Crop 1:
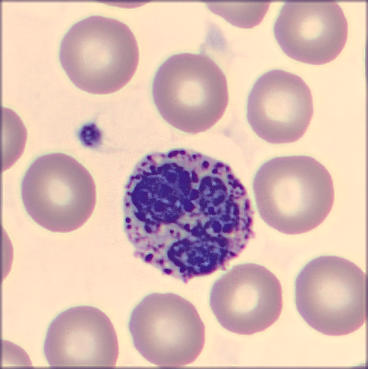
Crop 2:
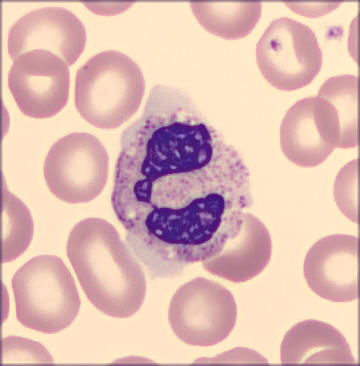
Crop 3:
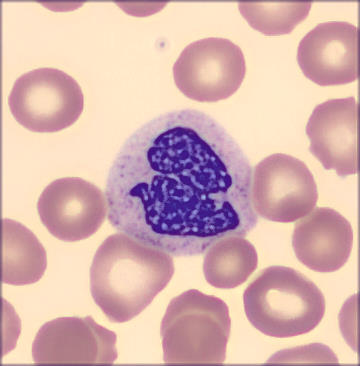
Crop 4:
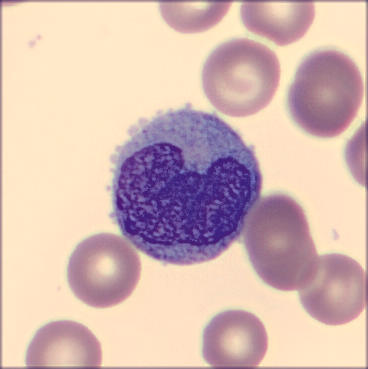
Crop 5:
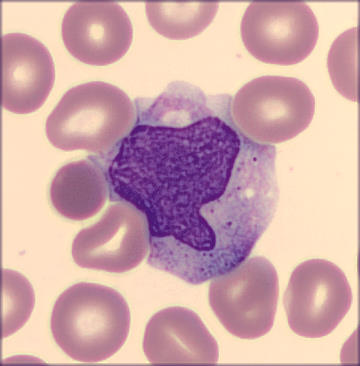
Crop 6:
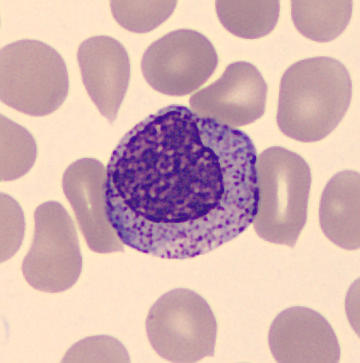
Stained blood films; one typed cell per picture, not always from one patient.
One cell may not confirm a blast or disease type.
Crop 1: basophil
Crop 2: neutrophil
Crop 3: neutrophil
Crop 4: monocyte
Crop 5: monocyte
Crop 6: myelocyte